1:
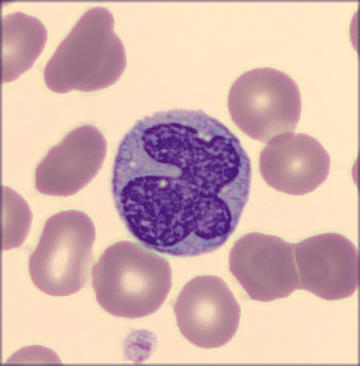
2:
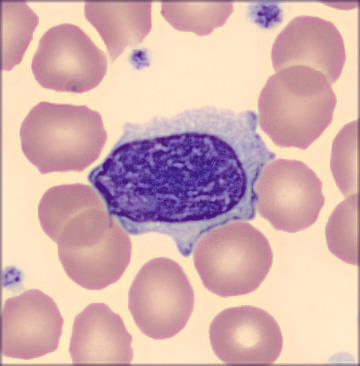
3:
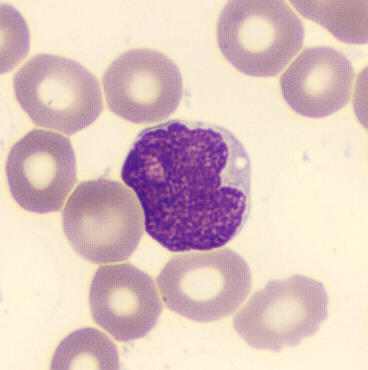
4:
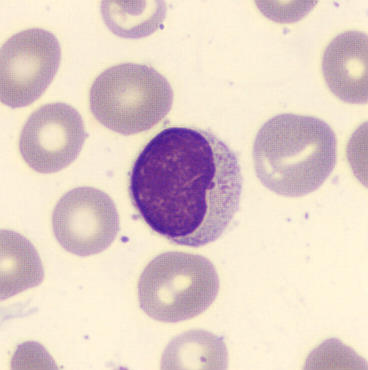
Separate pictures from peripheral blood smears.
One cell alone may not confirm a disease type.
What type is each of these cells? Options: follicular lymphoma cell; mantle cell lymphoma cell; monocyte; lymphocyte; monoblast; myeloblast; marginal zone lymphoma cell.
1: monocyte
2: marginal zone lymphoma cell
3: myeloblast
4: lymphocyte